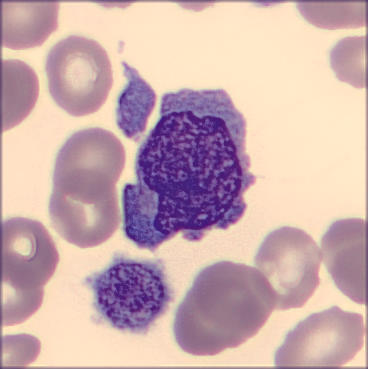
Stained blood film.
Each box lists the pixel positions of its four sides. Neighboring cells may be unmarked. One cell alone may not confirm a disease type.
left=87, top=244, right=155, bottom=333: giant platelet
left=122, top=87, right=256, bottom=245: monocyte